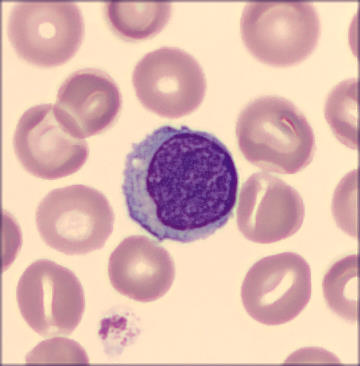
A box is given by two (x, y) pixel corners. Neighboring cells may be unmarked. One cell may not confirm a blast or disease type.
Blood smear, cell morphology.
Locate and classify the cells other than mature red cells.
Lymphocyte: (121, 124)-(238, 244)